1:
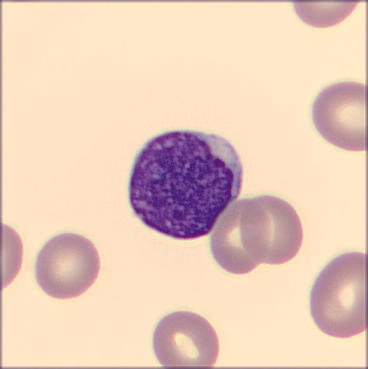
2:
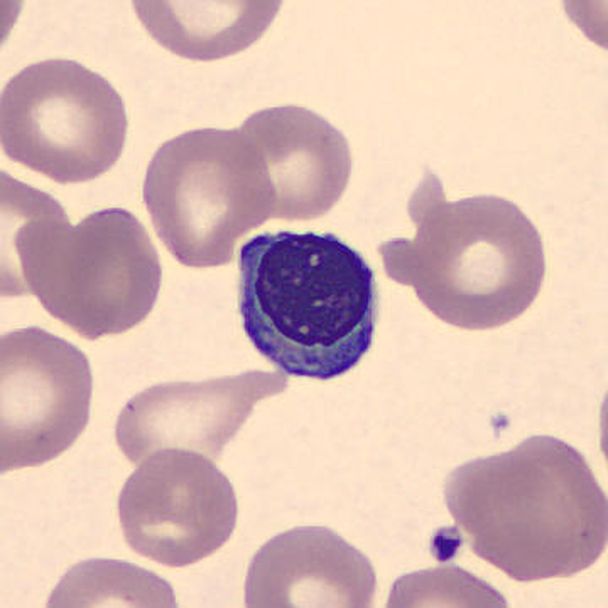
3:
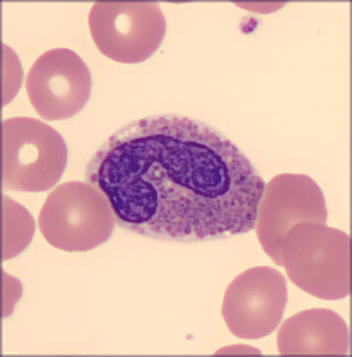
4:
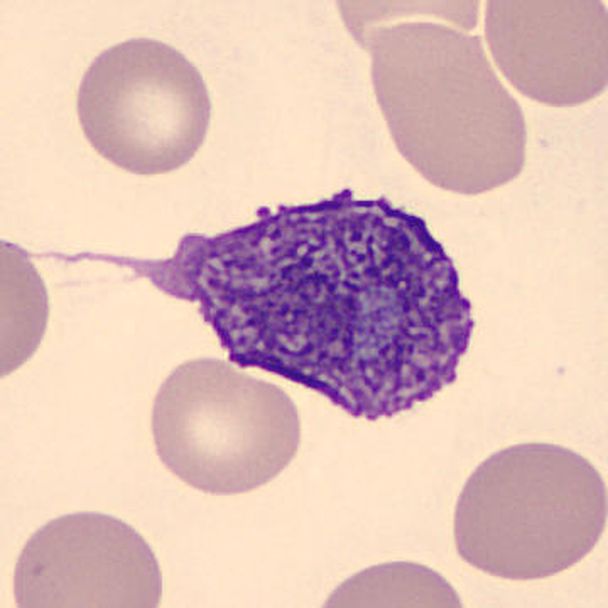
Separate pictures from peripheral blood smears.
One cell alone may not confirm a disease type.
1: lymphocyte
2: erythroblast
3: eosinophil
4: lysed cell